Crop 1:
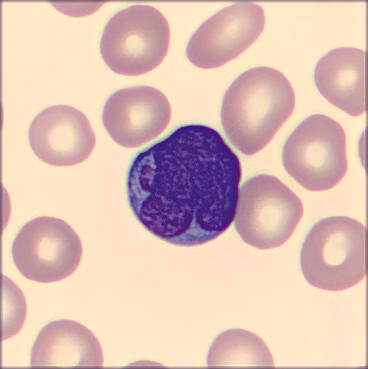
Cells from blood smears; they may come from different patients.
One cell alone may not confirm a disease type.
Lymphoblast.
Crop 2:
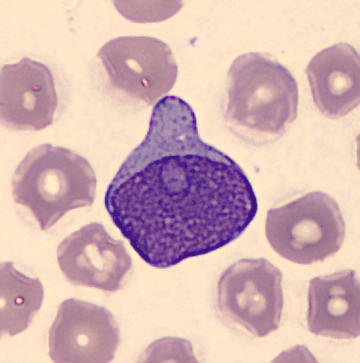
Myeloblast.
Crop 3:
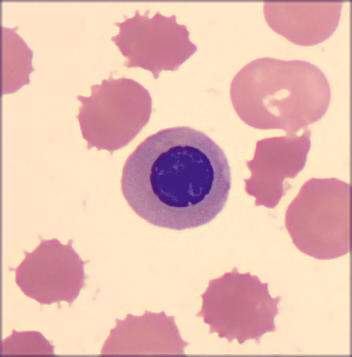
Erythroblast.
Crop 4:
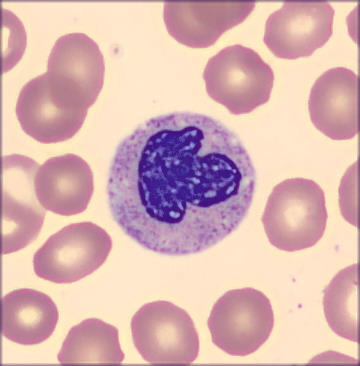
Neutrophil.
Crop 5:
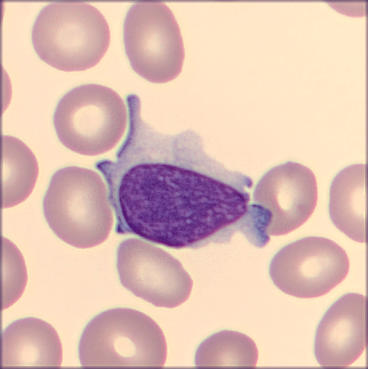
Hyperbasophilic/activated lymphocyte.
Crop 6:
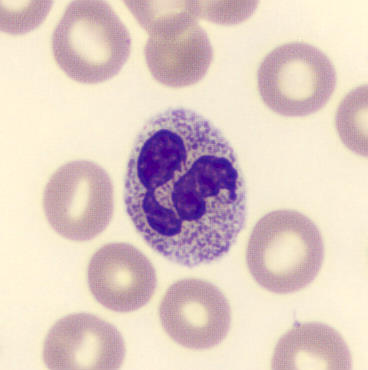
Neutrophil.